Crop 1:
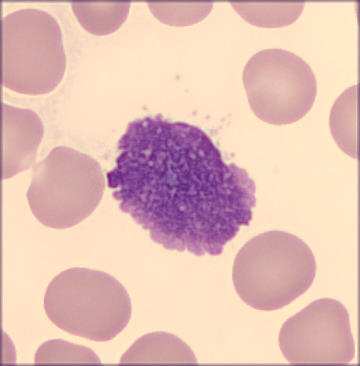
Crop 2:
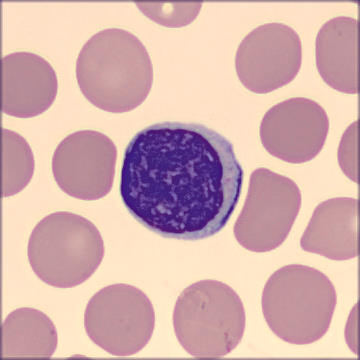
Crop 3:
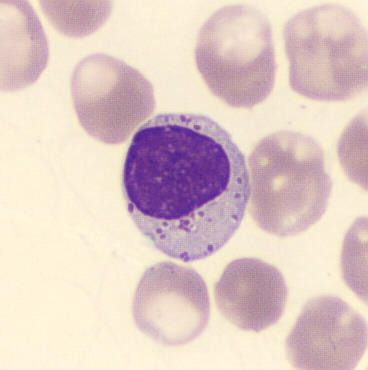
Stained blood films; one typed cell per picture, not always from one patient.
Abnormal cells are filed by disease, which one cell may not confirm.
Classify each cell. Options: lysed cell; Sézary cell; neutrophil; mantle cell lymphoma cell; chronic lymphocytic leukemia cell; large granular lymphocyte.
Crop 1: lysed cell
Crop 2: chronic lymphocytic leukemia cell
Crop 3: large granular lymphocyte